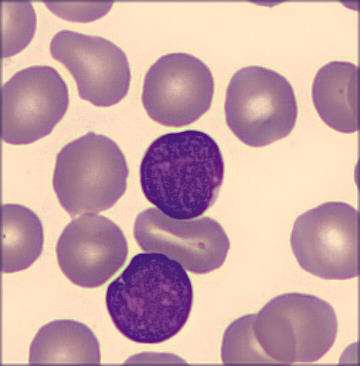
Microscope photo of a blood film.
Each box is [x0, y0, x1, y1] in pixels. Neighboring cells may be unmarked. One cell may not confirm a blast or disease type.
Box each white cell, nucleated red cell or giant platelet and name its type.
Follicular lymphoma cell: [100, 251, 190, 341]
Follicular lymphoma cell: [136, 128, 226, 218]